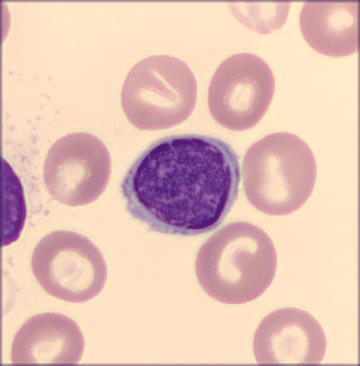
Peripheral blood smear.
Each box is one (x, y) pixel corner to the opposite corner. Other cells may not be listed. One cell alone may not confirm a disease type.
Chronic lymphocytic leukemia cell: (122, 133) to (239, 239)